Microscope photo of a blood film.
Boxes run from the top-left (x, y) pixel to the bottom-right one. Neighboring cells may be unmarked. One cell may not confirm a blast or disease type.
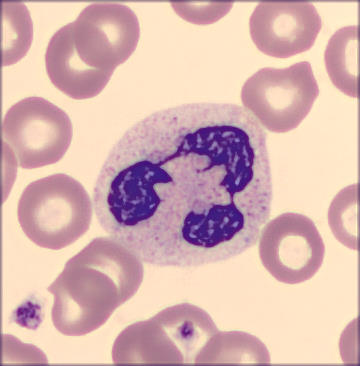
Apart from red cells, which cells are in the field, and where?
Neutrophil: (92, 98) to (274, 269)